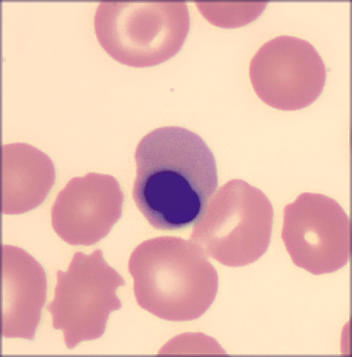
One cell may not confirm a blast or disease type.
Microscope photo of a blood film.
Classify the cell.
Erythroblast.